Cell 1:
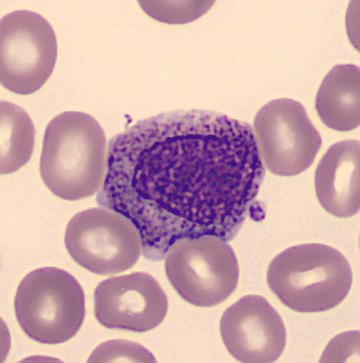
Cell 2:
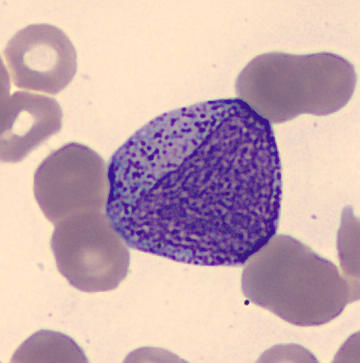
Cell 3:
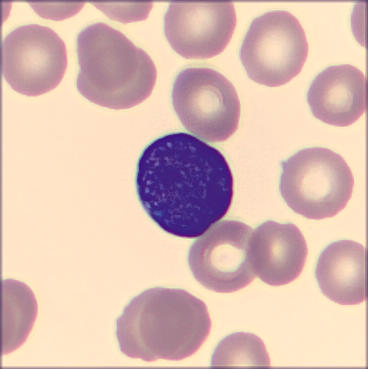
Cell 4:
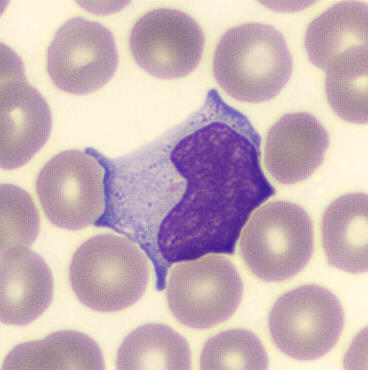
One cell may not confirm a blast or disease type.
Separate pictures from peripheral blood smears.
Cell 1: myelocyte
Cell 2: promyelocyte
Cell 3: lymphoblast
Cell 4: hyperbasophilic/activated lymphocyte